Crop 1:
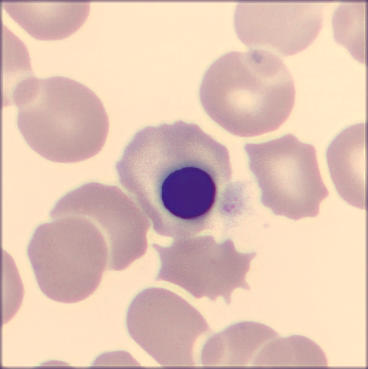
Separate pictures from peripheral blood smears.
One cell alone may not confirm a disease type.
Erythroblast.
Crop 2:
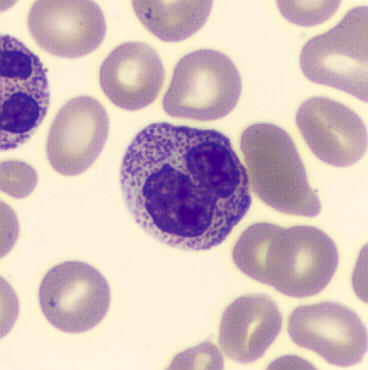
Metamyelocyte.
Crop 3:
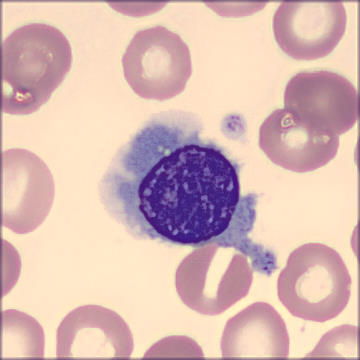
Large granular lymphocyte.
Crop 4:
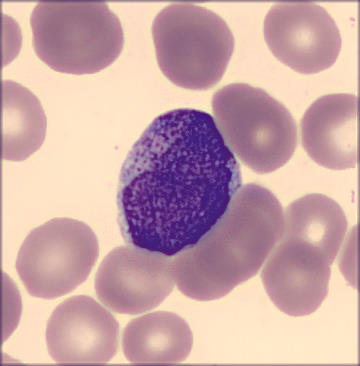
Acute promyelocytic leukemia (AML-M3) cell.
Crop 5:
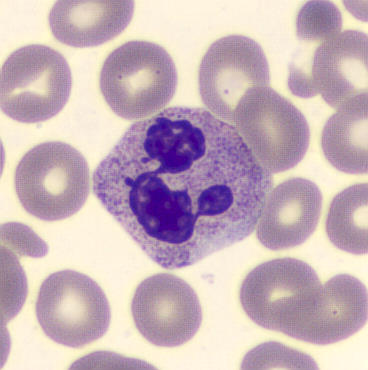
Neutrophil.
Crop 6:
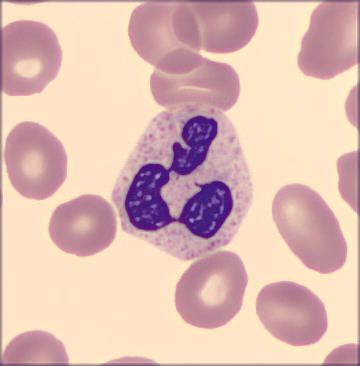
Neutrophil.